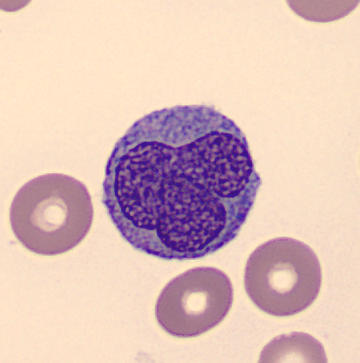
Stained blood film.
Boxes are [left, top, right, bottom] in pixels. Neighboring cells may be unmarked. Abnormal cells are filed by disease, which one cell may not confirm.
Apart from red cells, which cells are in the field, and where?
Monoblast: [101, 103, 261, 262]